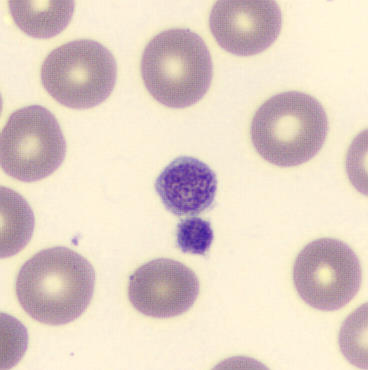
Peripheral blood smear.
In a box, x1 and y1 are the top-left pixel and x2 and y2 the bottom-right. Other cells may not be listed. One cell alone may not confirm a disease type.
Giant platelet: x1=142 y1=137 x2=232 y2=212